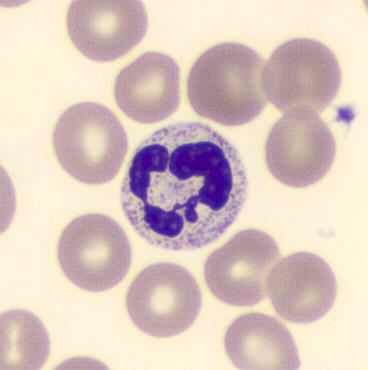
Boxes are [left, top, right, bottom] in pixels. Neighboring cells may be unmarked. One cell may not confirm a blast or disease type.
Blood smear, cell morphology.
Neutrophil: [119, 120, 249, 252]